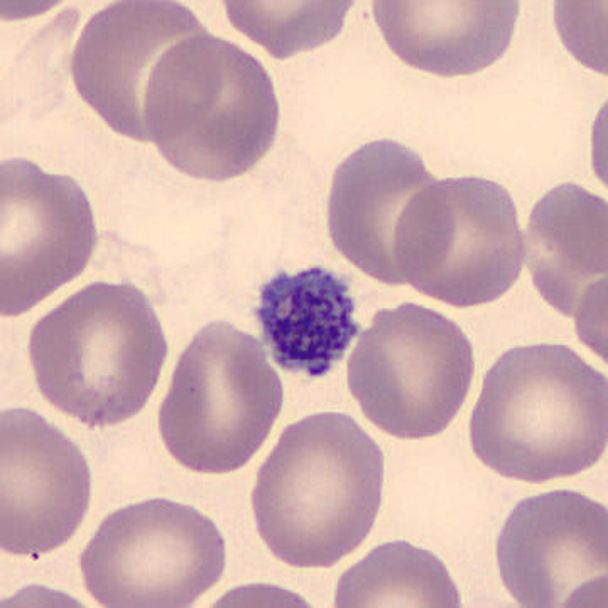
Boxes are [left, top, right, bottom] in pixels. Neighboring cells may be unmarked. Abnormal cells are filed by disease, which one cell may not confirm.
Stained blood film.
[254, 271, 355, 373]: giant platelet